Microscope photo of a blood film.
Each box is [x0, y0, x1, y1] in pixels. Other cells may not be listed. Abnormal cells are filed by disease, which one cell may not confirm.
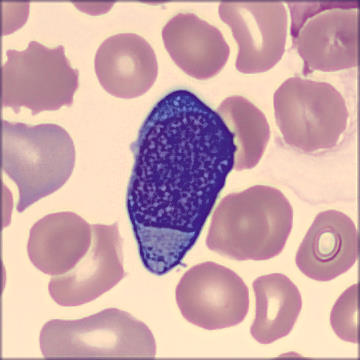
Lymphoblast: [124, 87, 236, 279]